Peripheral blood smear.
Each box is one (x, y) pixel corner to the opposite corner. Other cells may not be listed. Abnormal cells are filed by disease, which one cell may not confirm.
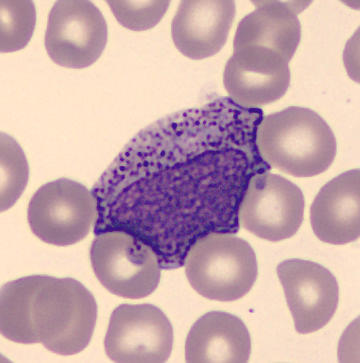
Promyelocyte: (87, 96) to (269, 271)